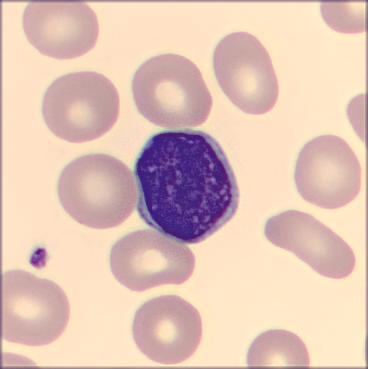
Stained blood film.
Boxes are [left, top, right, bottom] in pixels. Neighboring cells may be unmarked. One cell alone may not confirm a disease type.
Chronic lymphocytic leukemia cell: [131, 126, 240, 243]